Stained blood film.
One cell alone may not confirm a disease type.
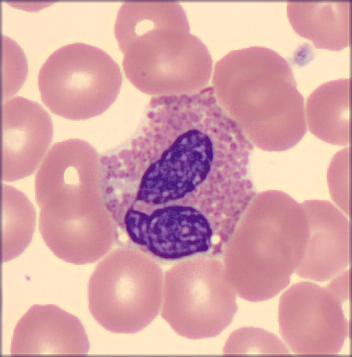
Cell type: eosinophil.